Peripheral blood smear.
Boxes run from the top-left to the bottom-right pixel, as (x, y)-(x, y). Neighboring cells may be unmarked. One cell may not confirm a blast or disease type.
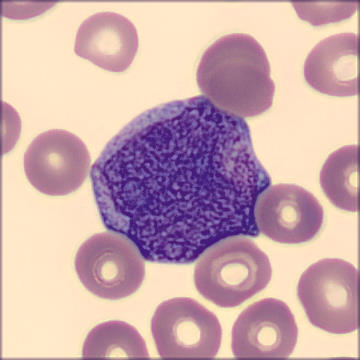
Acute promyelocytic leukemia (AML-M3) cell: (88, 95)-(274, 267)